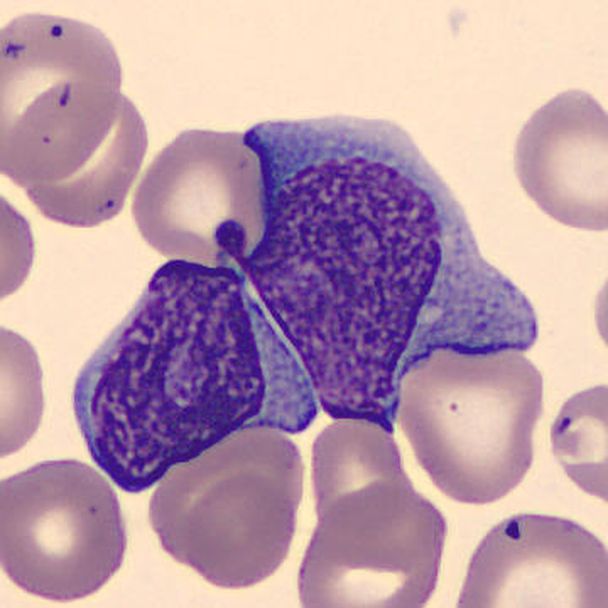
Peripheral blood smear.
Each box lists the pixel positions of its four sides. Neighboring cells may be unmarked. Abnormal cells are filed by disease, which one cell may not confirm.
Myeloblast: left=71, top=259, right=265, bottom=493
Myeloblast: left=223, top=113, right=536, bottom=435